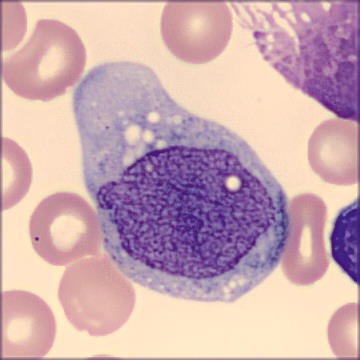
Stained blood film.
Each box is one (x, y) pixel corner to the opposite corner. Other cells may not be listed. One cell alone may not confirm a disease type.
Monoblast: (82, 67) to (287, 309)